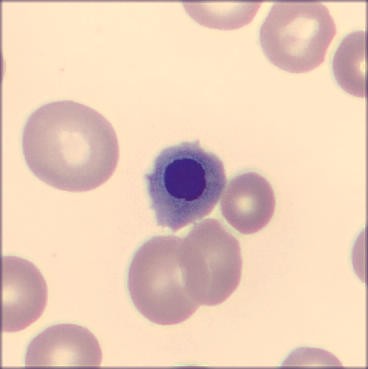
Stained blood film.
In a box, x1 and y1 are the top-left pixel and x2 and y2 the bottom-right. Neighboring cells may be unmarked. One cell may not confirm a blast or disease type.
Erythroblast: x1=144 y1=141 x2=226 y2=228